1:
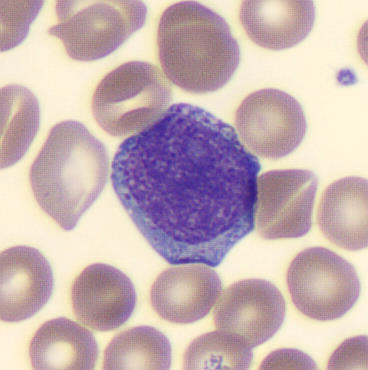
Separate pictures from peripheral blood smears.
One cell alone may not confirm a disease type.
Myeloblast.
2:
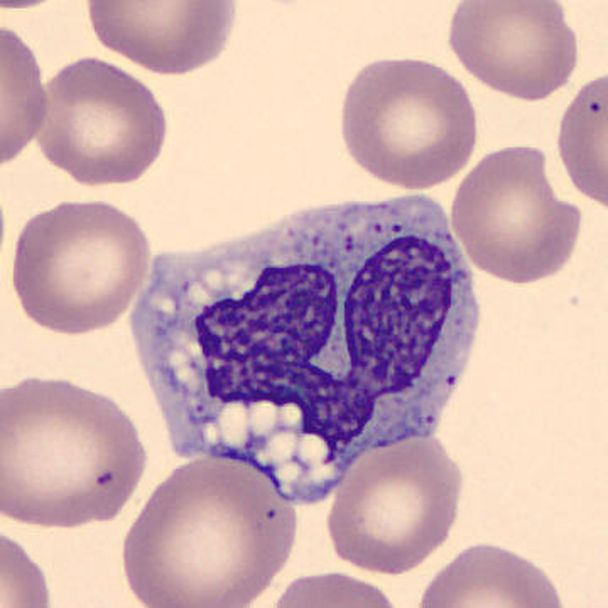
Monocyte.
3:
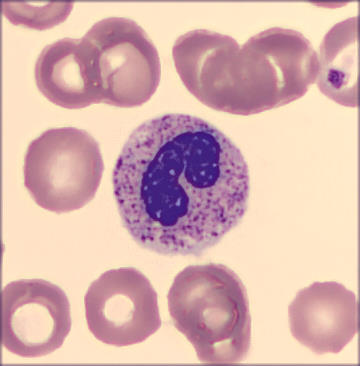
Neutrophil.
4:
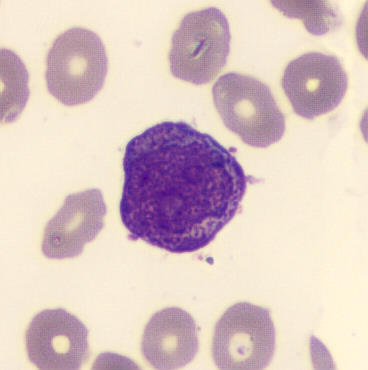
Acute promyelocytic leukemia (AML-M3) cell.
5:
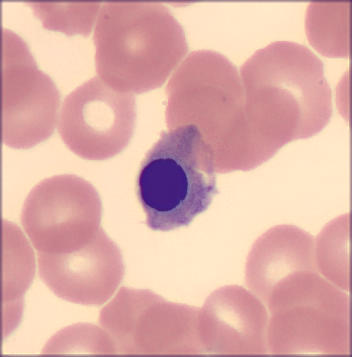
Erythroblast.
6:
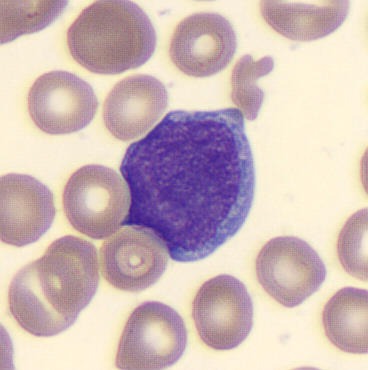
Myeloblast.